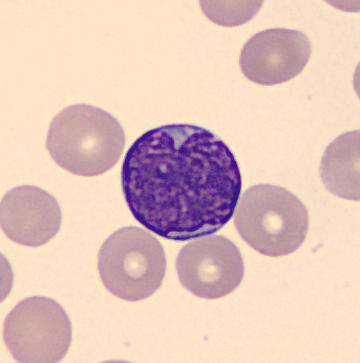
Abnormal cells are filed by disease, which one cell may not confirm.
Microscope photo of a blood film.
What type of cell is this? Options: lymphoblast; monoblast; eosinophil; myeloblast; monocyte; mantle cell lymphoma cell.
This is a lymphoblast.